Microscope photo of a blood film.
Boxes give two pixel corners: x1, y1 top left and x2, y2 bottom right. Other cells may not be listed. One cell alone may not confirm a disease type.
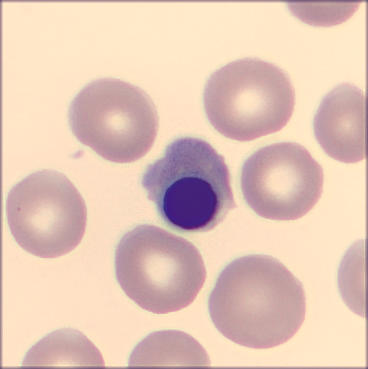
Erythroblast: x1=142 y1=135 x2=233 y2=232